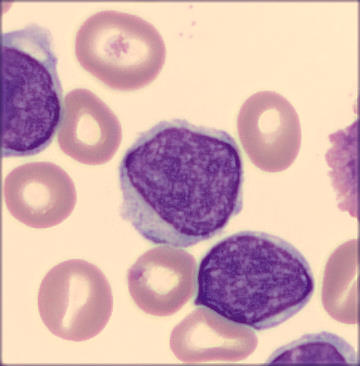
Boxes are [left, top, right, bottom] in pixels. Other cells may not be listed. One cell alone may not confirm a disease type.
Peripheral blood smear.
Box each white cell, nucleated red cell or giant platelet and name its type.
Chronic lymphocytic leukemia cell: [0, 24, 71, 152]
Chronic lymphocytic leukemia cell: [116, 118, 245, 247]
Chronic lymphocytic leukemia cell: [195, 229, 314, 330]
3 cells are marked: chronic lymphocytic leukemia cell (3).